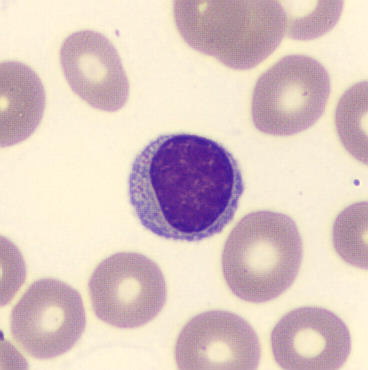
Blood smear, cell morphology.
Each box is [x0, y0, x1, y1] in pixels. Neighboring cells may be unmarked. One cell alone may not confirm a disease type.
[127, 129, 245, 243]: lymphocyte